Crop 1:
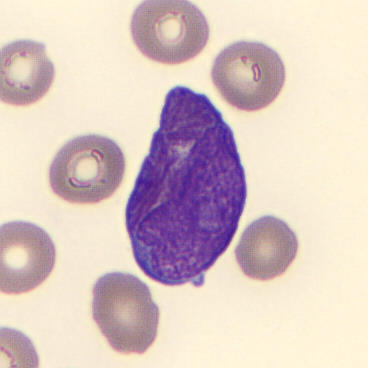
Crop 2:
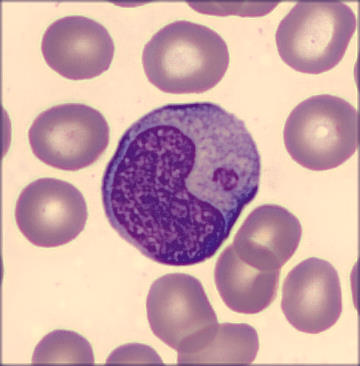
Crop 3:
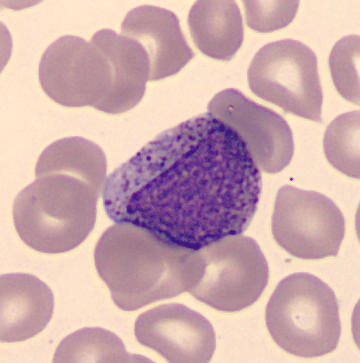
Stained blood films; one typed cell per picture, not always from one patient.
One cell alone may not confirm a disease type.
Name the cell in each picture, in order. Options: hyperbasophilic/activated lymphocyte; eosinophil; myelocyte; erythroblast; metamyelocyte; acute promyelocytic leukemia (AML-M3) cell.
Crop 1: acute promyelocytic leukemia (AML-M3) cell
Crop 2: hyperbasophilic/activated lymphocyte
Crop 3: myelocyte